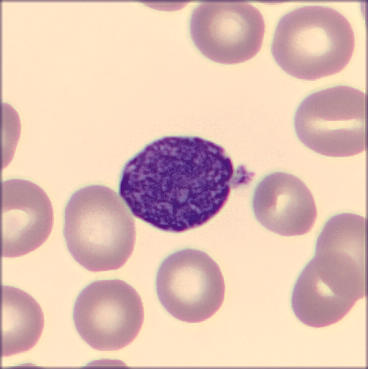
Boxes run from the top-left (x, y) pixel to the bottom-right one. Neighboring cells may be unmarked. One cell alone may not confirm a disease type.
Stained blood film.
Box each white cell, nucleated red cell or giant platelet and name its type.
Lymphoblast: (118, 133) to (234, 233)